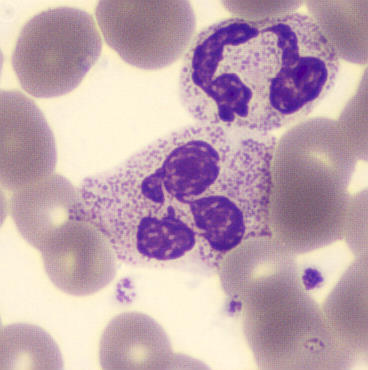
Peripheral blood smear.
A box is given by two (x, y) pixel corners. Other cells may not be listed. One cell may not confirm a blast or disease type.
(81, 118)-(273, 278): neutrophil
(178, 9)-(337, 135): neutrophil